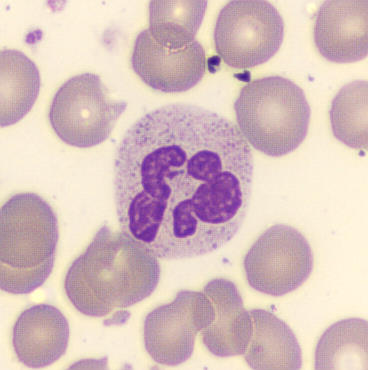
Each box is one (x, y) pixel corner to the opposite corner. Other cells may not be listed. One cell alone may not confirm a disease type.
Blood smear, cell morphology.
(110, 101) to (256, 261): neutrophil